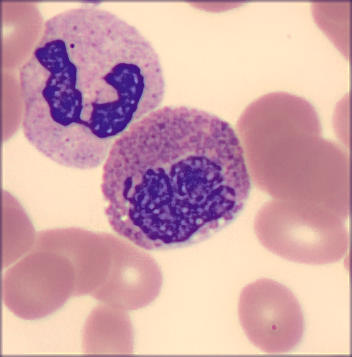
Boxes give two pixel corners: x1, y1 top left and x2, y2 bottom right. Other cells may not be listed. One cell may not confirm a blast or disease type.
Stained blood film.
Eosinophil: x1=19 y1=7 x2=165 y2=171
Eosinophil: x1=100 y1=103 x2=250 y2=250